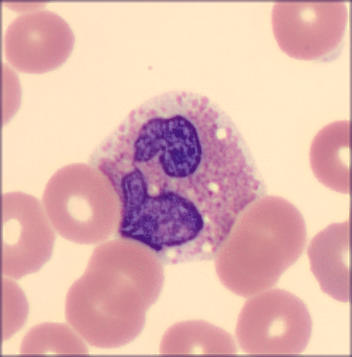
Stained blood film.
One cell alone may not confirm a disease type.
Cell type: eosinophil.